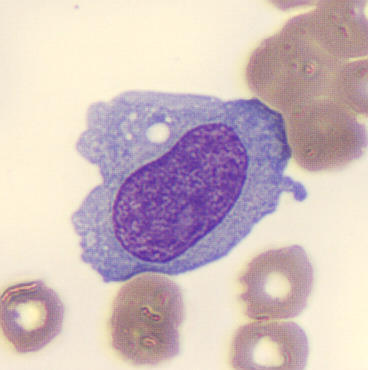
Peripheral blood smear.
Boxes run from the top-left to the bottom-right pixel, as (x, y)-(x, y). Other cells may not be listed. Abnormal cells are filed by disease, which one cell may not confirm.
Monoblast: (68, 83)-(297, 281)